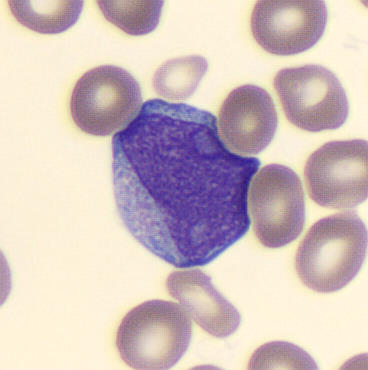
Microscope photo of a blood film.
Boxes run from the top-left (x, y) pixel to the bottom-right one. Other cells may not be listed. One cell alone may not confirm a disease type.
(105, 96) to (261, 272): myeloblast